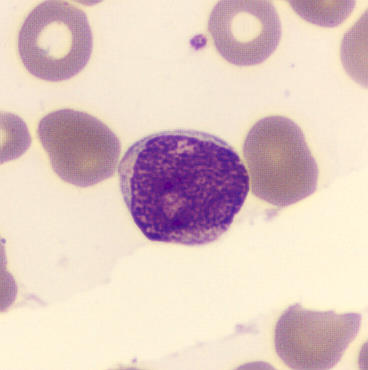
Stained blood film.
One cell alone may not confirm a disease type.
Cell type: myeloblast.